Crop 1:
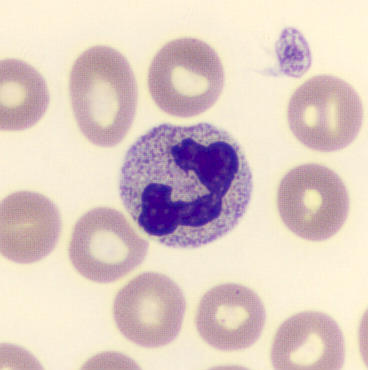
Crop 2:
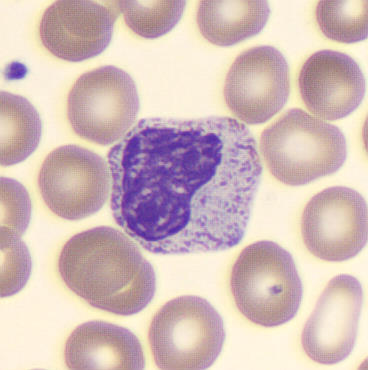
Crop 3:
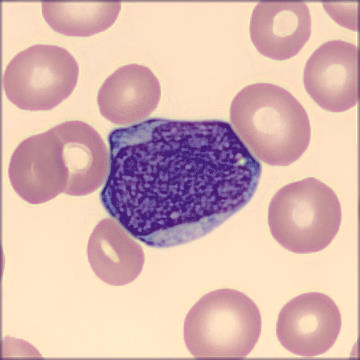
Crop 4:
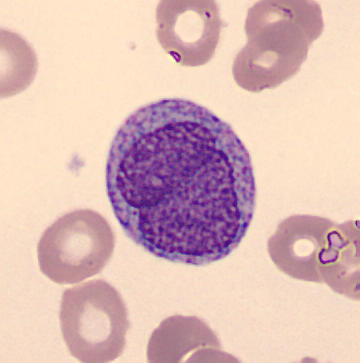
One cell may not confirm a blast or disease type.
Separate pictures from peripheral blood smears.
Crop 1: neutrophil
Crop 2: metamyelocyte
Crop 3: undifferentiated blast
Crop 4: monoblast